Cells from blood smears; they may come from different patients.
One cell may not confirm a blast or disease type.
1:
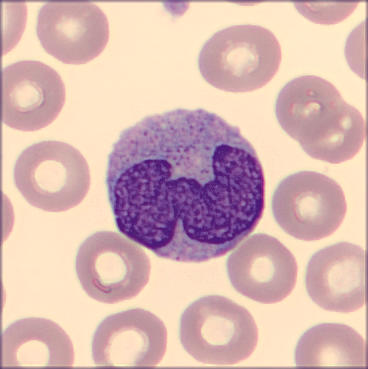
Monocyte.
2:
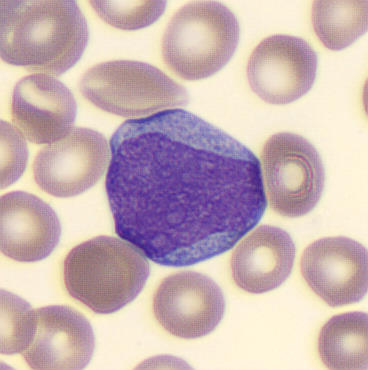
Myeloblast.
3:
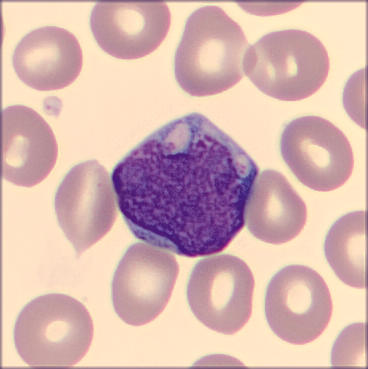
Lymphoblast.